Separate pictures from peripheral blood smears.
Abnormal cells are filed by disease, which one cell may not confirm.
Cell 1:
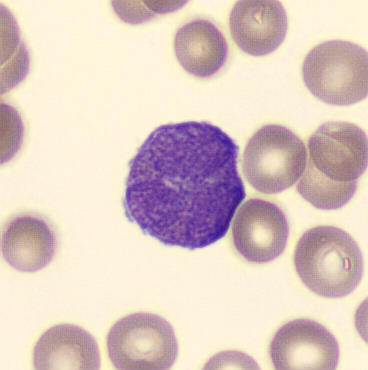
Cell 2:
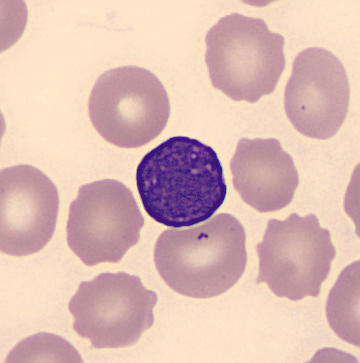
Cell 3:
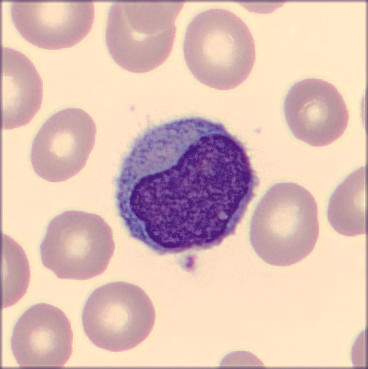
Cell 1: acute promyelocytic leukemia (AML-M3) cell
Cell 2: follicular lymphoma cell
Cell 3: lymphocyte